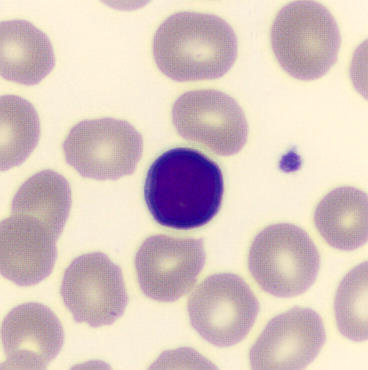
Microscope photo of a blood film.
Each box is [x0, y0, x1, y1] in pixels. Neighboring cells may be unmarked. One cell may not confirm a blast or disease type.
[139, 144, 227, 231]: chronic lymphocytic leukemia cell